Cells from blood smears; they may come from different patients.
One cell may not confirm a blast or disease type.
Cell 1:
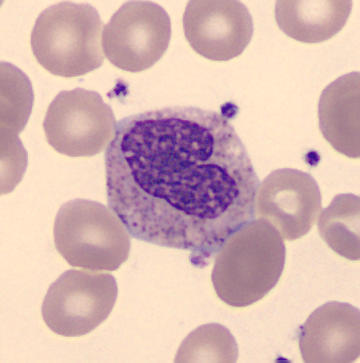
Metamyelocyte.
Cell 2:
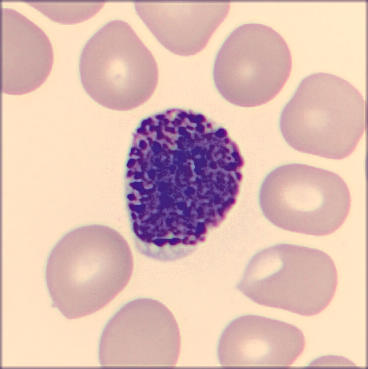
Basophil.
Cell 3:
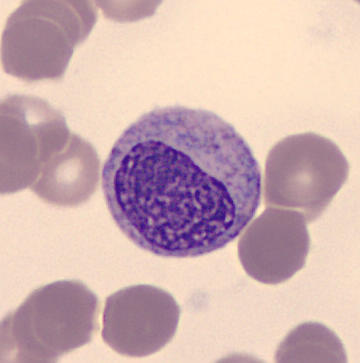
Myelocyte.
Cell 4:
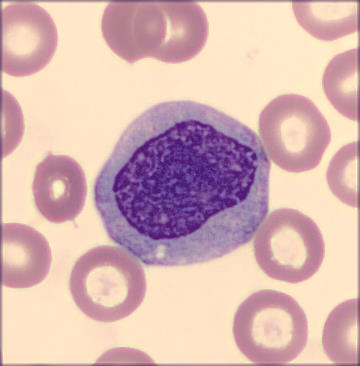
Monocyte.